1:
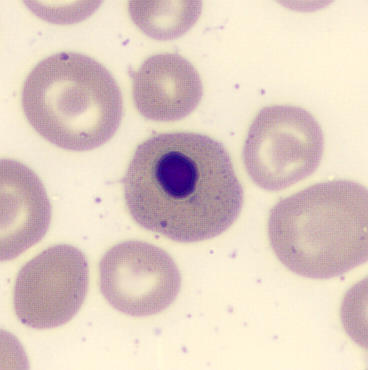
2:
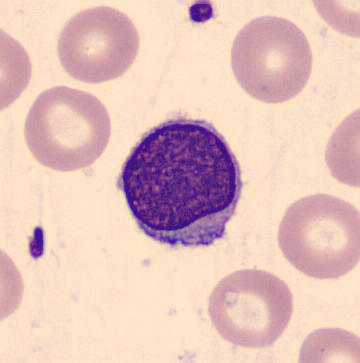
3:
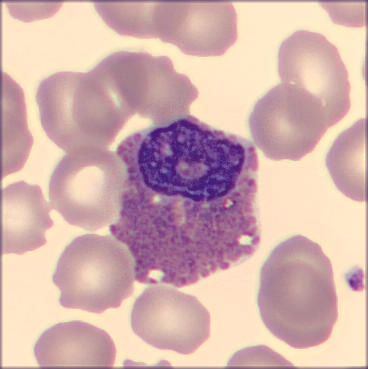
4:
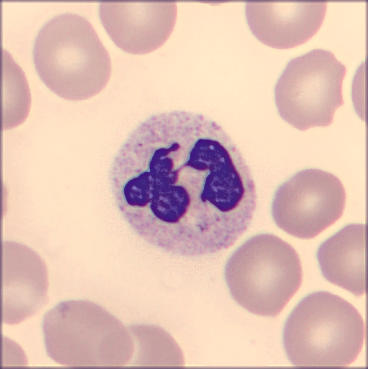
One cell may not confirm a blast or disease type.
Stained blood films; one typed cell per picture, not always from one patient.
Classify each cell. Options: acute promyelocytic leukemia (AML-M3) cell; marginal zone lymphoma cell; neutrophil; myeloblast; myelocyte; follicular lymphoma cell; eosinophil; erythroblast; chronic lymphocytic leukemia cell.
1: erythroblast
2: marginal zone lymphoma cell
3: eosinophil
4: neutrophil